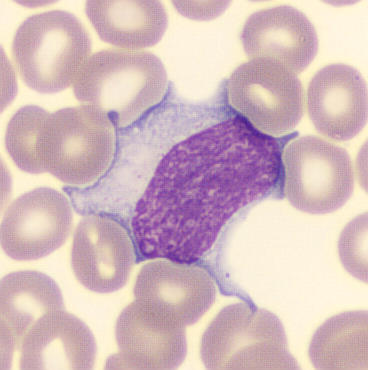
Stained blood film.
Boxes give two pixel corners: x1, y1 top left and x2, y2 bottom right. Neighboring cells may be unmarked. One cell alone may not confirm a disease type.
Hyperbasophilic/activated lymphocyte: x1=69 y1=89 x2=289 y2=265